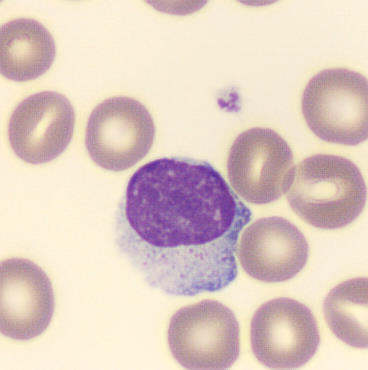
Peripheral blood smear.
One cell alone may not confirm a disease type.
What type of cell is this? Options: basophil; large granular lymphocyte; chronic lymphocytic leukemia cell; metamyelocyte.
Large granular lymphocyte.